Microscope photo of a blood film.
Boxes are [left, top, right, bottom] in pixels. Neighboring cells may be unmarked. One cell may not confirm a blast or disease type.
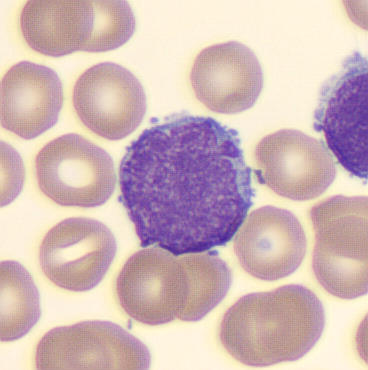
Mantle cell lymphoma cell: [114, 107, 257, 257]
Mantle cell lymphoma cell: [310, 47, 368, 188]